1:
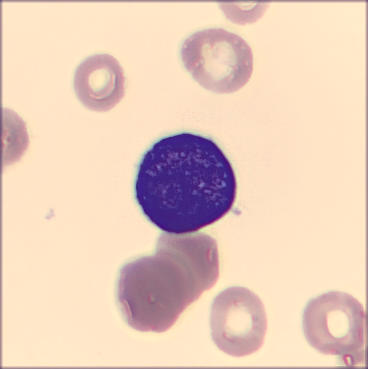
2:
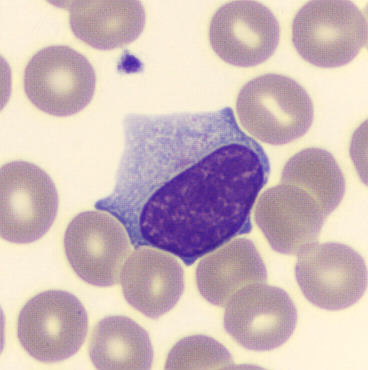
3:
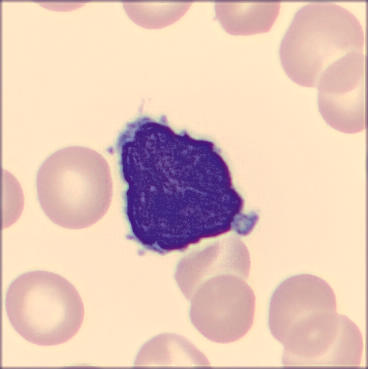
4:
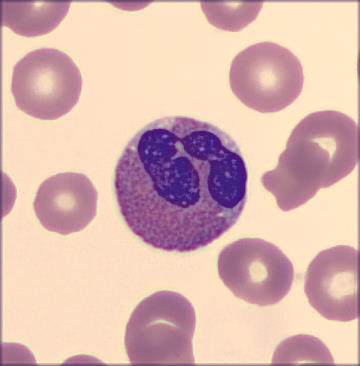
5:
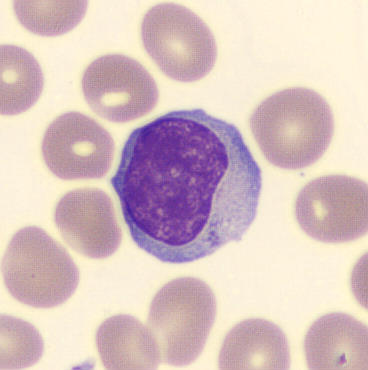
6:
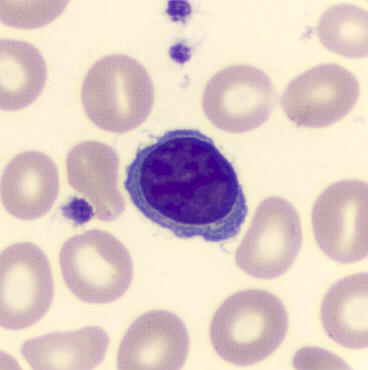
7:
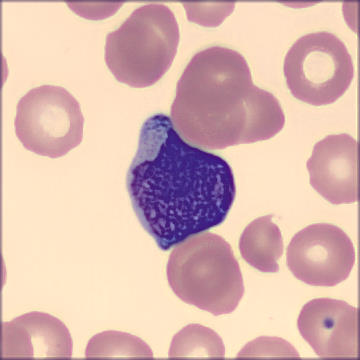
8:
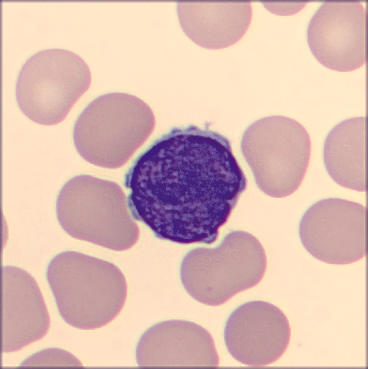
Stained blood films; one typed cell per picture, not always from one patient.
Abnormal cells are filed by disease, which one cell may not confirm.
1: lymphoblast
2: hyperbasophilic/activated lymphocyte
3: Sézary cell
4: eosinophil
5: hyperbasophilic/activated lymphocyte
6: lymphocyte
7: undifferentiated blast
8: Sézary cell